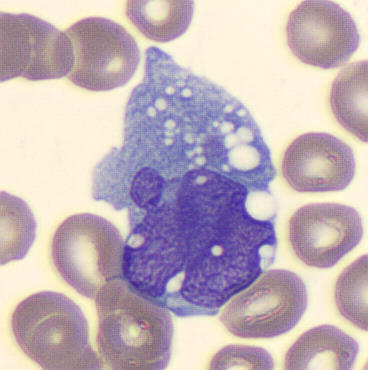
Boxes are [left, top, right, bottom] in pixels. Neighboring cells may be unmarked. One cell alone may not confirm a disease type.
Microscope photo of a blood film.
Monoblast: [90, 38, 284, 325]